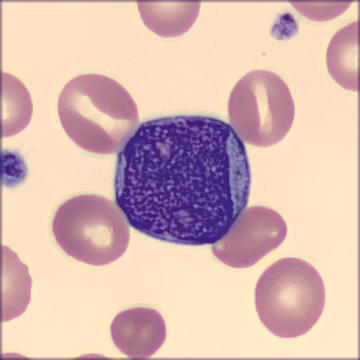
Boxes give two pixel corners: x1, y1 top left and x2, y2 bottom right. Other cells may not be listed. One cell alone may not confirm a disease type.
Stained blood film.
x1=113 y1=112 x2=252 y2=247: undifferentiated blast